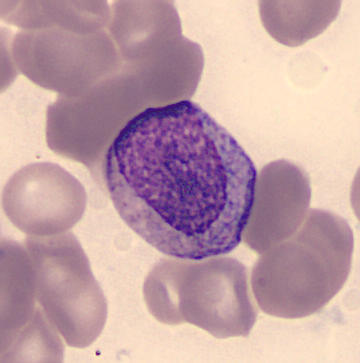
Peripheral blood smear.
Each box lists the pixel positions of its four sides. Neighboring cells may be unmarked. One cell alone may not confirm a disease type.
Myelocyte: left=102, top=99, right=256, bottom=261